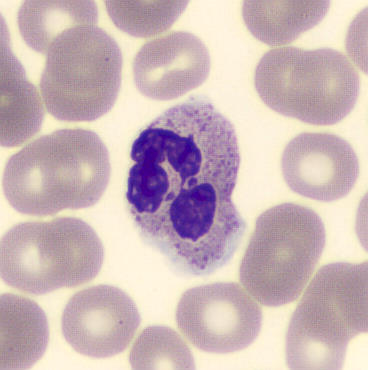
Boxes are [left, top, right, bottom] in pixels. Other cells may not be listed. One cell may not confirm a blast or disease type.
Stained blood film.
Neutrophil: [123, 100, 247, 277]